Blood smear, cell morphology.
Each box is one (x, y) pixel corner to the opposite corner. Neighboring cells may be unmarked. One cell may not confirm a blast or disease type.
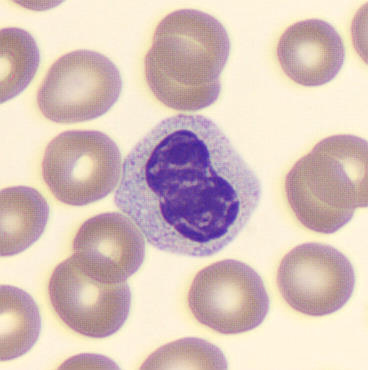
Metamyelocyte: (113, 110) to (262, 260)